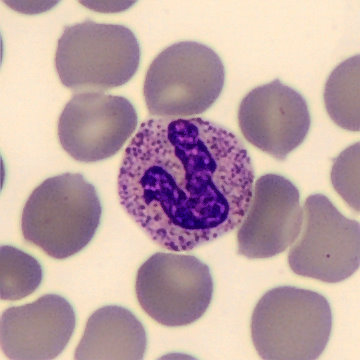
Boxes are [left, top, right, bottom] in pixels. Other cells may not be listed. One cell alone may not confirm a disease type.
Stained blood film.
Neutrophil: [114, 113, 256, 254]